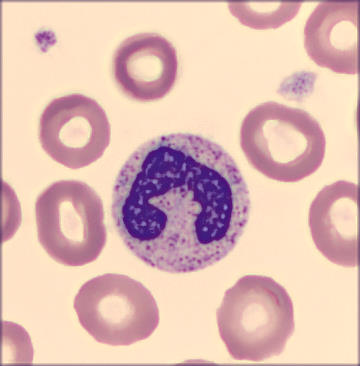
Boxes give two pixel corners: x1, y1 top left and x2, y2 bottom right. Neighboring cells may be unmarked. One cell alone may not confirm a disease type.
Blood smear, cell morphology.
x1=109 y1=132 x2=250 y2=277: neutrophil